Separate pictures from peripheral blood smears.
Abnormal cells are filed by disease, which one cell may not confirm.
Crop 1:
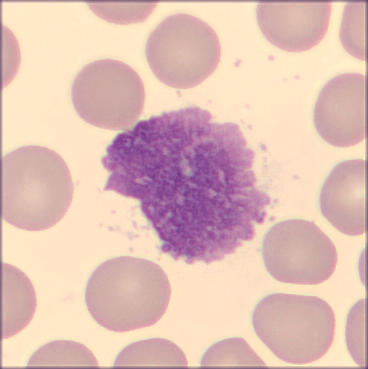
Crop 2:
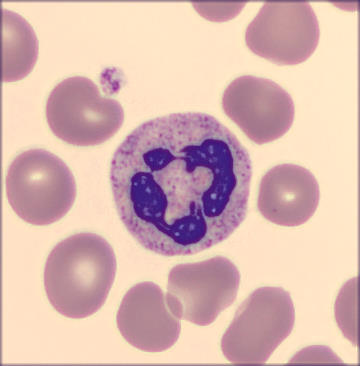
Crop 1: lysed cell
Crop 2: neutrophil